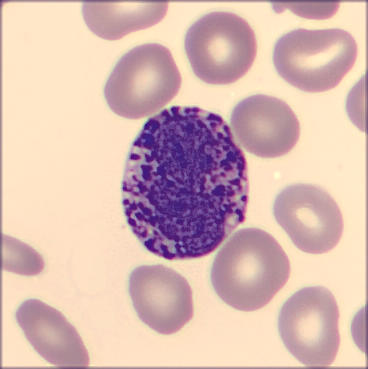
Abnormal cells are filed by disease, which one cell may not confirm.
Peripheral blood smear.
The cell is a basophil.